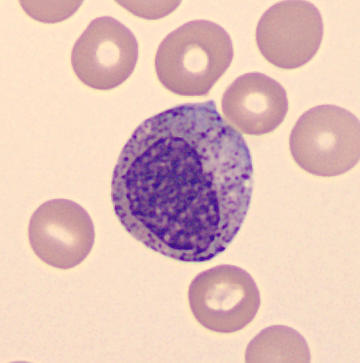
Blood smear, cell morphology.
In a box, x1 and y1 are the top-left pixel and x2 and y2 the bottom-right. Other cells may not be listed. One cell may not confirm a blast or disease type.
Promyelocyte: x1=109 y1=101 x2=255 y2=264